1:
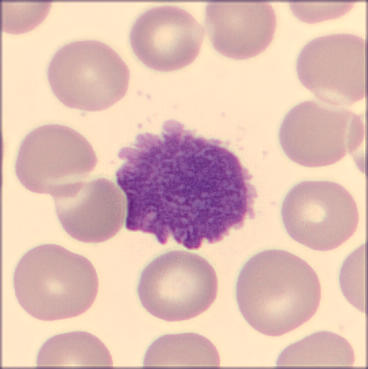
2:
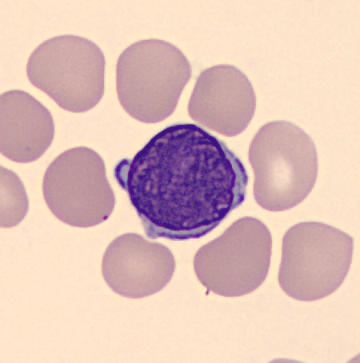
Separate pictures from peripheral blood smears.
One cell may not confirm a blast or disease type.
1: lysed cell
2: Sézary cell